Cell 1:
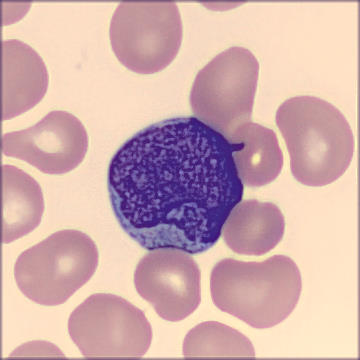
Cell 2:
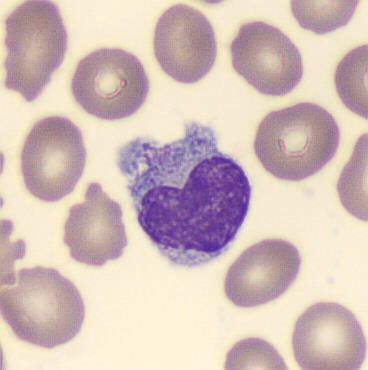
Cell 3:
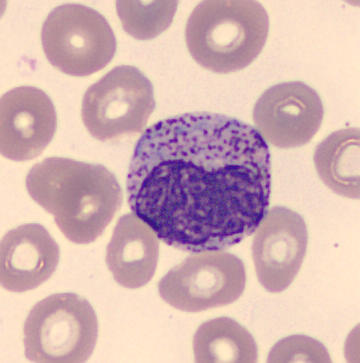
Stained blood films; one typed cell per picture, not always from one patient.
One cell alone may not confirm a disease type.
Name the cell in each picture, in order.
Cell 1: myeloblast
Cell 2: large granular lymphocyte
Cell 3: metamyelocyte